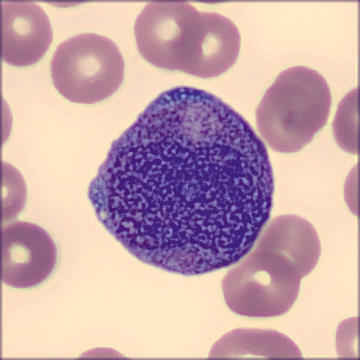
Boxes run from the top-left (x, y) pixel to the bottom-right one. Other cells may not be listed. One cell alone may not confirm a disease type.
Peripheral blood smear.
Acute promyelocytic leukemia (AML-M3) cell: (89, 86) to (272, 278)